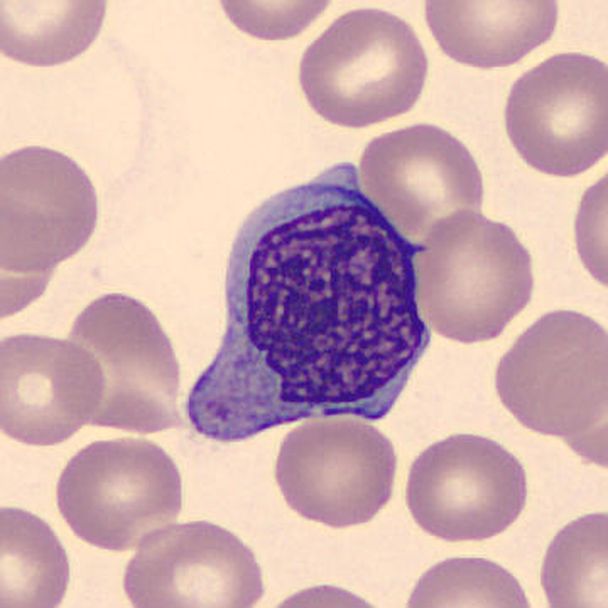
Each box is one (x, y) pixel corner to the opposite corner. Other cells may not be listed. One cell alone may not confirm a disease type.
Blood smear, cell morphology.
Marginal zone lymphoma cell: (191, 163) to (431, 441)